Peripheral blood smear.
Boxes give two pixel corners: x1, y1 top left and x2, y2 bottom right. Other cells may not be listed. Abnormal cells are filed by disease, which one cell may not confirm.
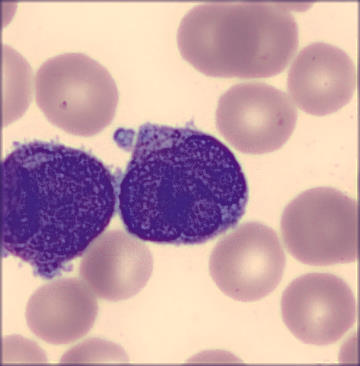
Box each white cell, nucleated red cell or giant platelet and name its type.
Acute promyelocytic leukemia (AML-M3) cell: x1=0 y1=138 x2=114 y2=279
Acute promyelocytic leukemia (AML-M3) cell: x1=117 y1=120 x2=249 y2=248